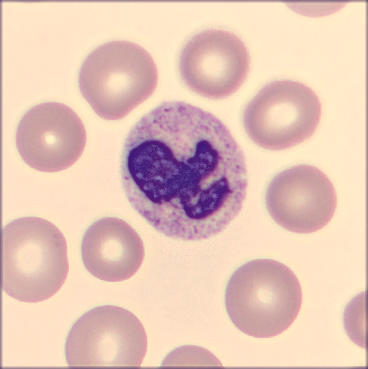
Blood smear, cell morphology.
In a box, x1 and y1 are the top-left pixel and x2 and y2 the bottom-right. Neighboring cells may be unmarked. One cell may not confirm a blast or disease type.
x1=119 y1=100 x2=249 y2=242: neutrophil